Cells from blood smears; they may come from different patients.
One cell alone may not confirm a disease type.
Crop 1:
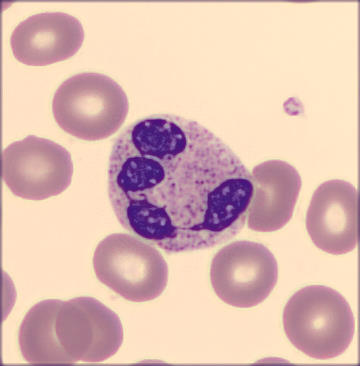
Neutrophil.
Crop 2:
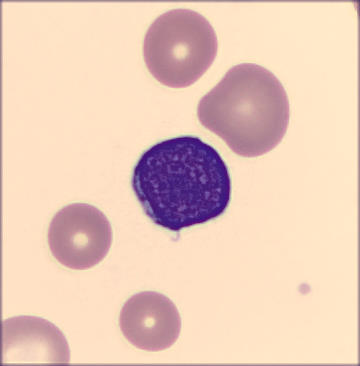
Lymphoblast.
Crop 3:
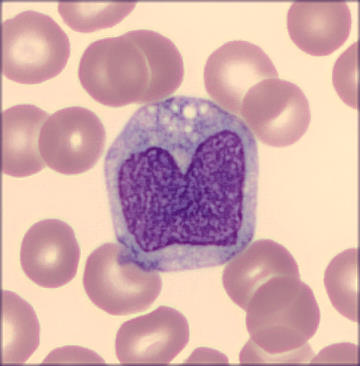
Monocyte.
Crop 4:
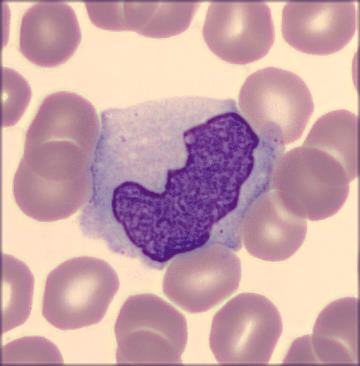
Monocyte.
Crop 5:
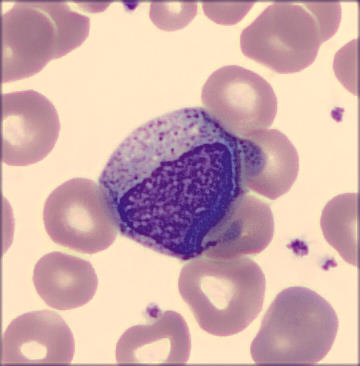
Myelocyte.
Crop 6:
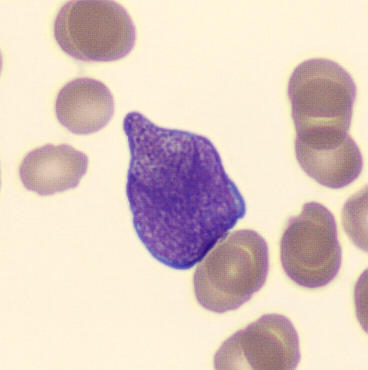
Acute promyelocytic leukemia (AML-M3) cell.